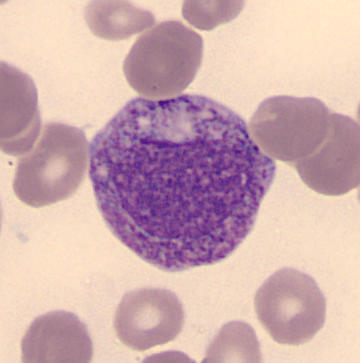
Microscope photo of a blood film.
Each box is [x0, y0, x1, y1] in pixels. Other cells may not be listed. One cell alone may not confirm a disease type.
Monocyte: [84, 90, 276, 273]